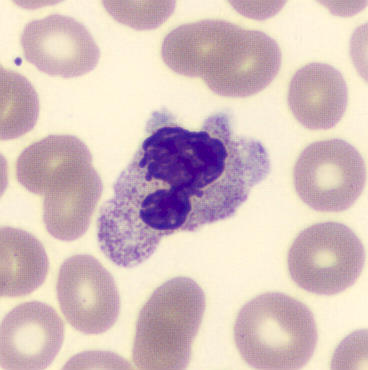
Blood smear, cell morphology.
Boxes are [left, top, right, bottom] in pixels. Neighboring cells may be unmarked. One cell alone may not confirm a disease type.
Neutrophil: [94, 107, 266, 270]